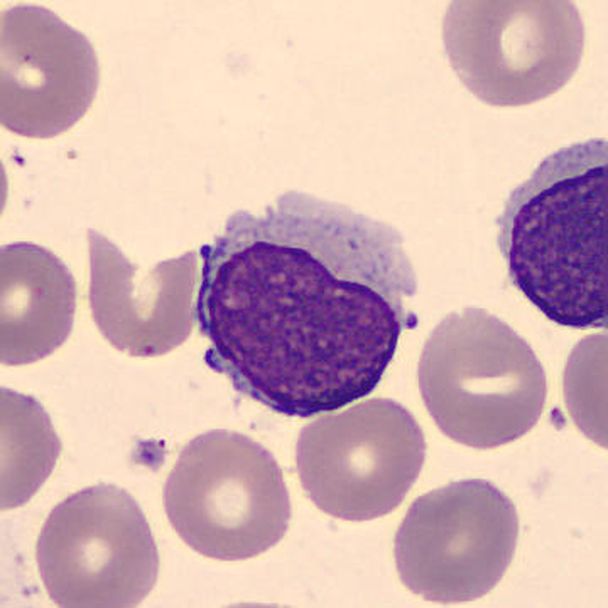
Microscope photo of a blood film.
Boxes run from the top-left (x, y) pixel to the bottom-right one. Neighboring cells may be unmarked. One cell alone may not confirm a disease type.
Marginal zone lymphoma cell: (196, 191) to (417, 421)